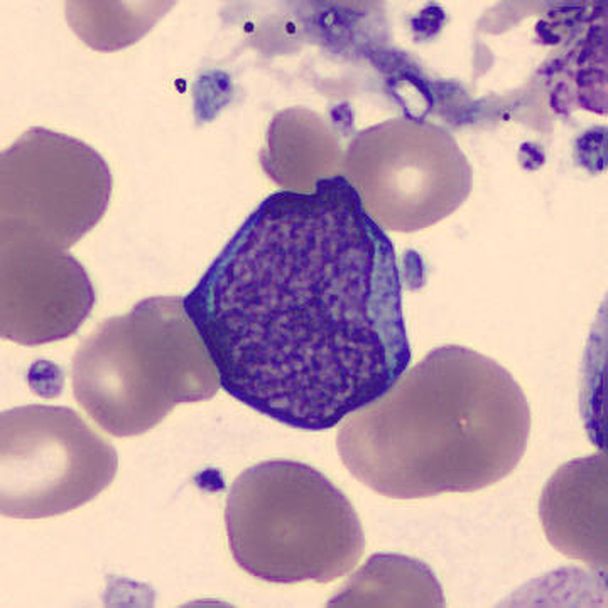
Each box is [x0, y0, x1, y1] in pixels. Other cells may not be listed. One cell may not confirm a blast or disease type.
Peripheral blood smear.
Myeloblast: [184, 177, 411, 431]